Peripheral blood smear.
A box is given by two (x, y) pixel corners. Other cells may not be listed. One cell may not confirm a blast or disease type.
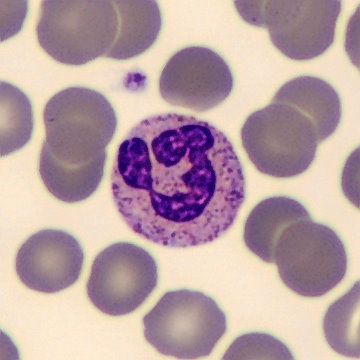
(107, 111)-(246, 251): neutrophil